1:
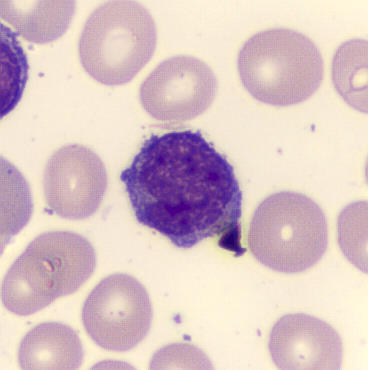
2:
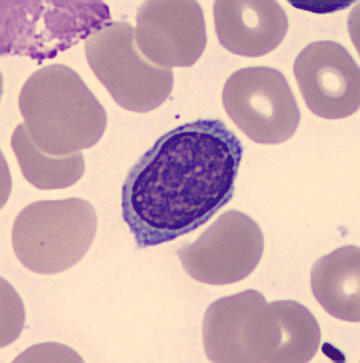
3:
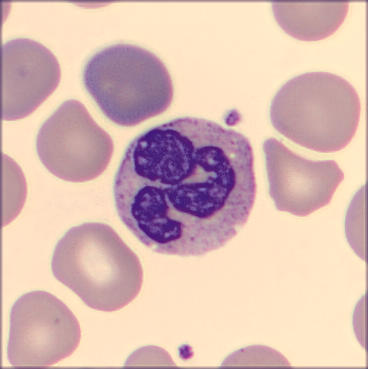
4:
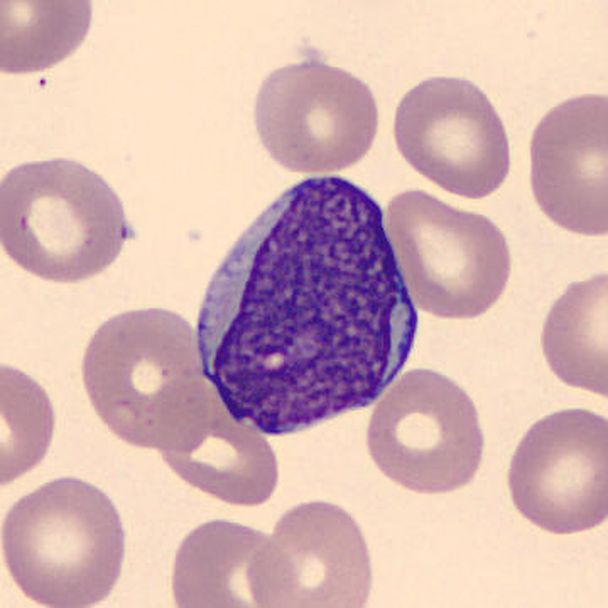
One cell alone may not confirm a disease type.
Cells from blood smears; they may come from different patients.
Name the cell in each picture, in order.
1: lymphoblast
2: chronic lymphocytic leukemia cell
3: neutrophil
4: monoblast